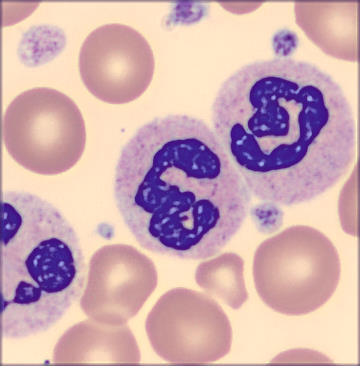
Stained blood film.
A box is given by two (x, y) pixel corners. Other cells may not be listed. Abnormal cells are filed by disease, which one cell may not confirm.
Neutrophil: (109, 115)-(247, 262)
Neutrophil: (210, 57)-(354, 207)